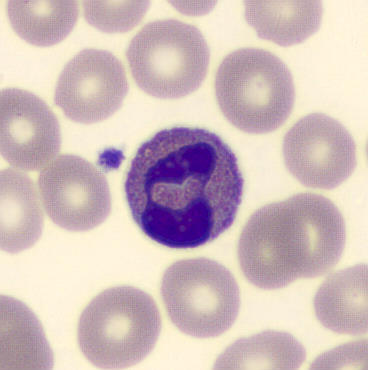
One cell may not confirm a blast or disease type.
Stained blood film.
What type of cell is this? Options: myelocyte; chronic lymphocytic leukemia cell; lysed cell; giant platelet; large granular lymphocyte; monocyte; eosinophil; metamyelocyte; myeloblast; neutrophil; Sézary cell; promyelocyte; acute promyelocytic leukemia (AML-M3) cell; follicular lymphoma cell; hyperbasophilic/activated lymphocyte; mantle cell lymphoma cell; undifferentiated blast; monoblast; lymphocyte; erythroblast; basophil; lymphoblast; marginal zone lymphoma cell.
The cell is an eosinophil.